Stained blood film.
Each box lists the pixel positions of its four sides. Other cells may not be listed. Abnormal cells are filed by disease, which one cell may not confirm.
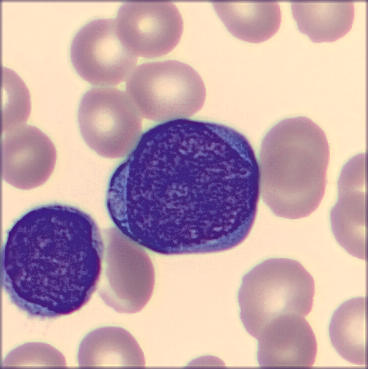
left=2, top=201, right=102, bottom=320: lymphoblast
left=103, top=117, right=262, bottom=257: lymphoblast